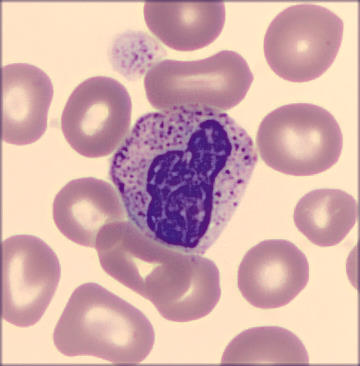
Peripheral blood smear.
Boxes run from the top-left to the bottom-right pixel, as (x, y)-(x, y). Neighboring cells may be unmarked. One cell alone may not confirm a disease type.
Neutrophil: (108, 100)-(256, 259)